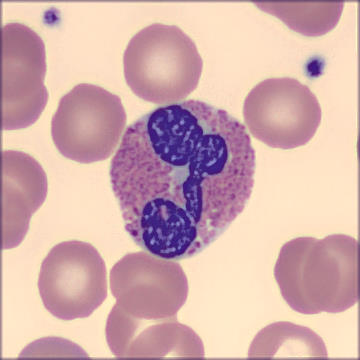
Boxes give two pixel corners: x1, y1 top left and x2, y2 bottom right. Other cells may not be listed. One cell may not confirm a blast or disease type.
Microscope photo of a blood film.
Eosinophil: x1=109 y1=98 x2=257 y2=261